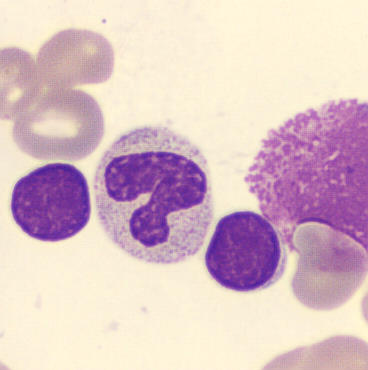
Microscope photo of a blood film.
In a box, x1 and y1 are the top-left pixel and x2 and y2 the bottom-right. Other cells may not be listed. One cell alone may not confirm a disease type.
4 cells are marked: follicular lymphoma cell (2), neutrophil (1) and lysed cell (1).
Follicular lymphoma cell: x1=3 y1=143 x2=90 y2=240
Neutrophil: x1=95 y1=111 x2=204 y2=259
Follicular lymphoma cell: x1=203 y1=208 x2=286 y2=292
Lysed cell: x1=267 y1=104 x2=368 y2=220